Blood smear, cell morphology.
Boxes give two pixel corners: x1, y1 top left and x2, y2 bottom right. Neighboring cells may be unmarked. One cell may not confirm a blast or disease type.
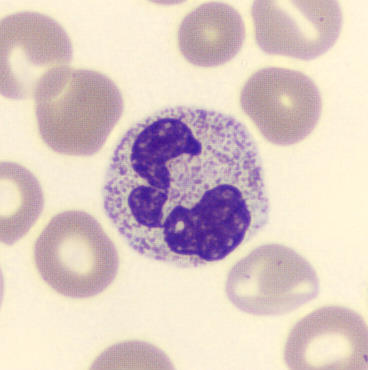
Neutrophil: x1=99 y1=102 x2=269 y2=270